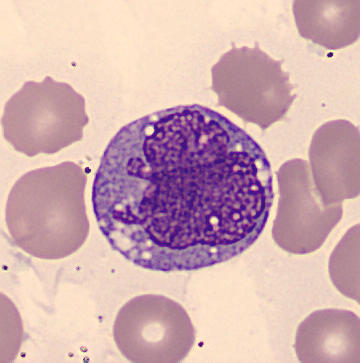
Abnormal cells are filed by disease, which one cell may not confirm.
Peripheral blood smear.
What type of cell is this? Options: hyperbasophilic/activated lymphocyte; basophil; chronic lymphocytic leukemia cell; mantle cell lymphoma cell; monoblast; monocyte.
This is a monoblast.